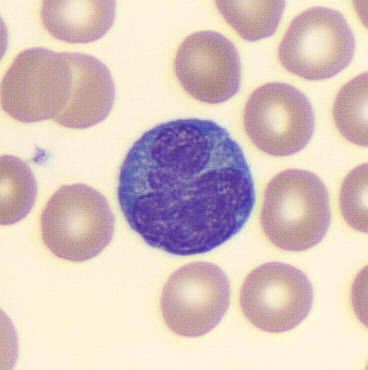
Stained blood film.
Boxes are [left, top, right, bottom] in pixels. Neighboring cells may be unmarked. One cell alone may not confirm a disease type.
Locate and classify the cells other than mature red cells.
Hyperbasophilic/activated lymphocyte: [113, 113, 260, 260]